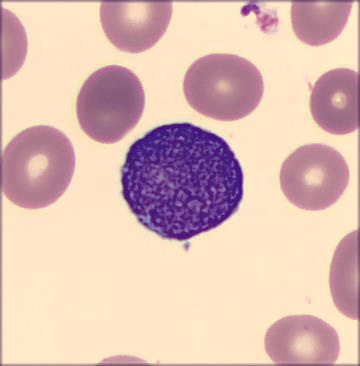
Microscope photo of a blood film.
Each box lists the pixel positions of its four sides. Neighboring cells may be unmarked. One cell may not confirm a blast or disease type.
left=119, top=119, right=245, bottom=241: lymphoblast